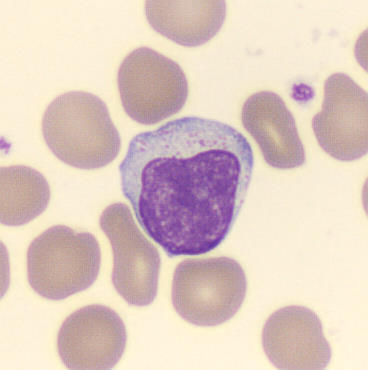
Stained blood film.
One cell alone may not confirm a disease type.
The cell is a large granular lymphocyte.